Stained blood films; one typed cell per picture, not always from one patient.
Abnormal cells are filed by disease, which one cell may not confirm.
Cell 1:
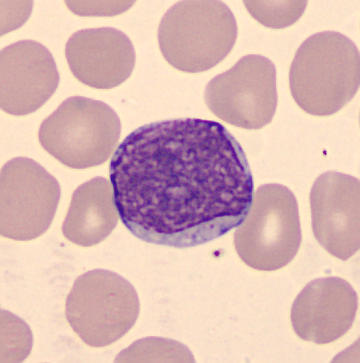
Mantle cell lymphoma cell.
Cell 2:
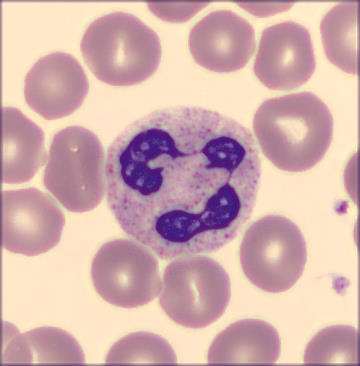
Neutrophil.
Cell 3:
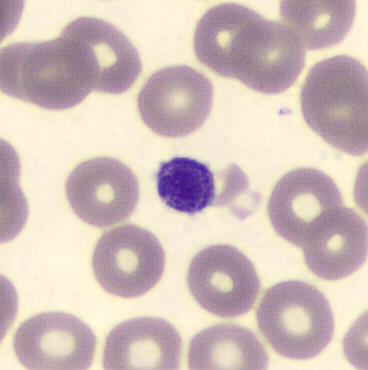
Giant platelet.
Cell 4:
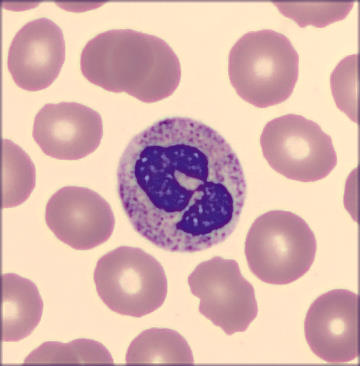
Neutrophil.
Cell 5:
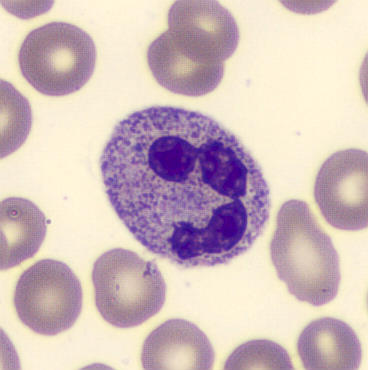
Neutrophil.
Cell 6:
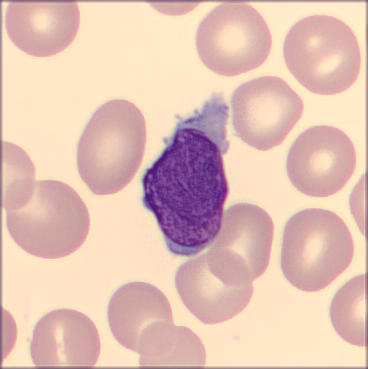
Sézary cell.